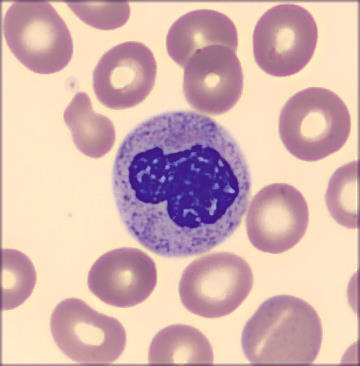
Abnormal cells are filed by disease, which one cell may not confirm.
Microscope photo of a blood film.
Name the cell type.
This is a neutrophil.